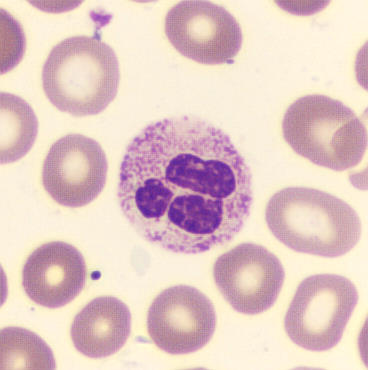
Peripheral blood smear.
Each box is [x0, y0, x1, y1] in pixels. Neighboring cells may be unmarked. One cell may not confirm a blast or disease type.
Neutrophil: [114, 114, 255, 258]